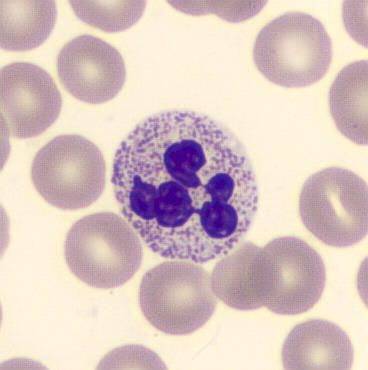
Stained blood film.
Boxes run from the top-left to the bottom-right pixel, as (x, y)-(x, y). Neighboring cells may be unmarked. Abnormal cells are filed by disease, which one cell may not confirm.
(109, 108)-(261, 264): neutrophil